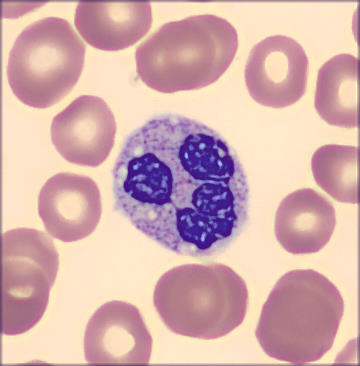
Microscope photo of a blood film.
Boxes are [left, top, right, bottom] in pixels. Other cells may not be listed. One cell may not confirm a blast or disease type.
Neutrophil: [109, 112, 251, 260]